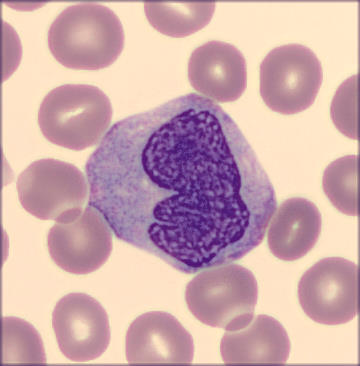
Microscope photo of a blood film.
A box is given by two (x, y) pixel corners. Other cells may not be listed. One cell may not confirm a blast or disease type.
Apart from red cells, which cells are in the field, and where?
Monocyte: (84, 91)-(275, 277)